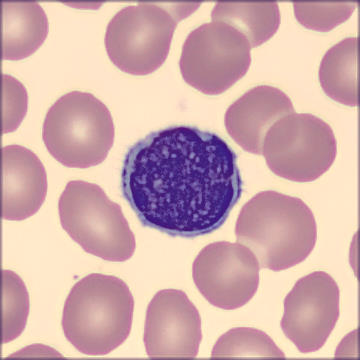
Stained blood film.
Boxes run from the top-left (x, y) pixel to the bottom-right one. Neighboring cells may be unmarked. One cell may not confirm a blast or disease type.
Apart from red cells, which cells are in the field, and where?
Chronic lymphocytic leukemia cell: (121, 122) to (243, 240)